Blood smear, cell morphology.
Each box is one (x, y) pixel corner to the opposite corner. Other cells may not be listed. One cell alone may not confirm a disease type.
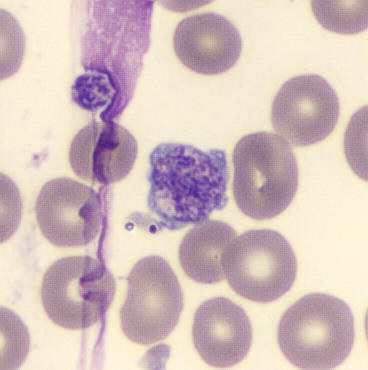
Neutrophil: (69, 0) to (176, 108)
Giant platelet: (140, 138) to (229, 232)